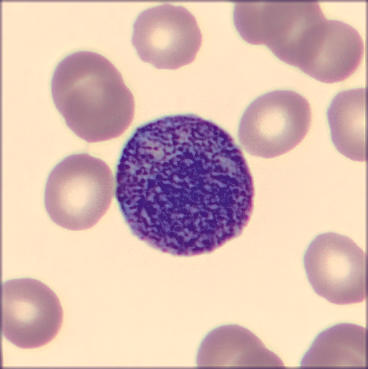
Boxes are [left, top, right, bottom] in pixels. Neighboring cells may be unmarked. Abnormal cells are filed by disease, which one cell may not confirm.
Blood smear, cell morphology.
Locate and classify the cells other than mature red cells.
Myelocyte: [112, 112, 255, 259]